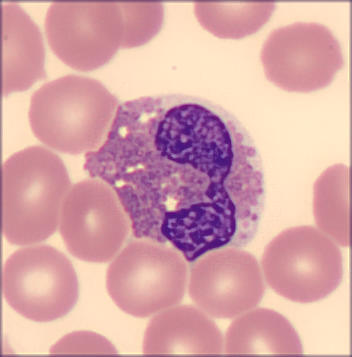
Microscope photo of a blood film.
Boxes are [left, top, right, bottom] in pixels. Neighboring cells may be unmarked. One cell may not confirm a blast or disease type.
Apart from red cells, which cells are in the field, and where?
Eosinophil: [85, 89, 266, 264]